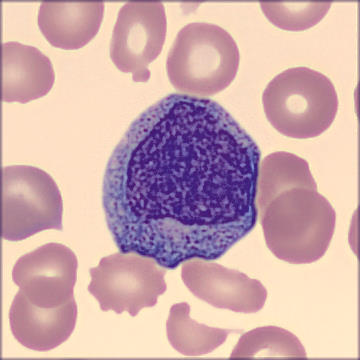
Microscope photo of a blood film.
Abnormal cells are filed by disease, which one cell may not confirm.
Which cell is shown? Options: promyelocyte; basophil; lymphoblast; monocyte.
Promyelocyte.